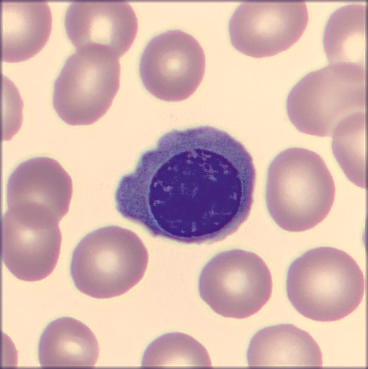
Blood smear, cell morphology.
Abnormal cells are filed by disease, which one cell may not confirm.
Erythroblast.